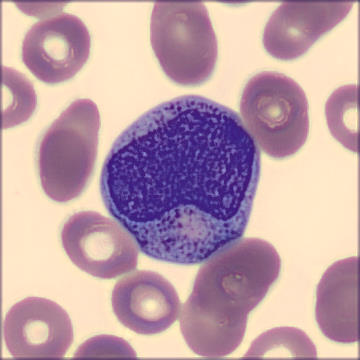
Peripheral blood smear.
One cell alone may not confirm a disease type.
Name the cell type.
Acute promyelocytic leukemia (AML-M3) cell.